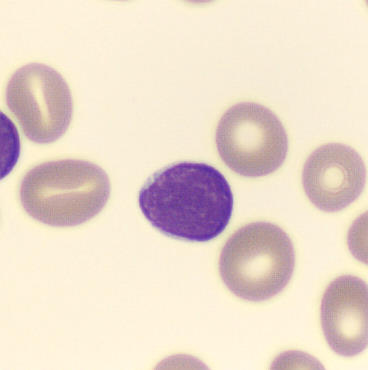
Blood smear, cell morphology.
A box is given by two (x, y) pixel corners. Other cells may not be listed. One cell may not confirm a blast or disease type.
Follicular lymphoma cell: (136, 159)-(236, 242)